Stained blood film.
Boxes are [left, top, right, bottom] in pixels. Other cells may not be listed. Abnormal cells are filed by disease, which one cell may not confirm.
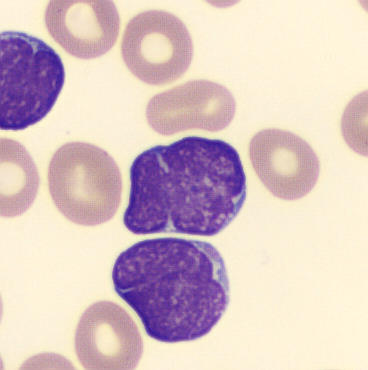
Mantle cell lymphoma cell: [112, 234, 231, 343]
Mantle cell lymphoma cell: [124, 133, 249, 240]